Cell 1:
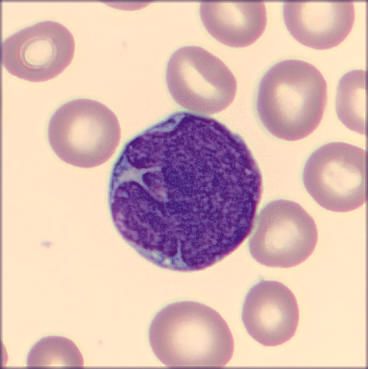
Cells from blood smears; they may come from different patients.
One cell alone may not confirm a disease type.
Lymphoblast.
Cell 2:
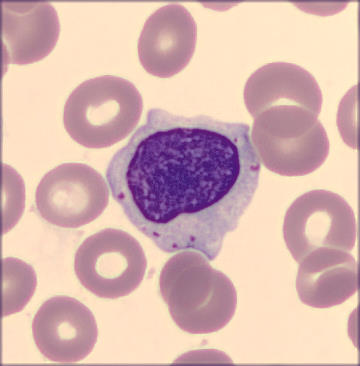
Large granular lymphocyte.
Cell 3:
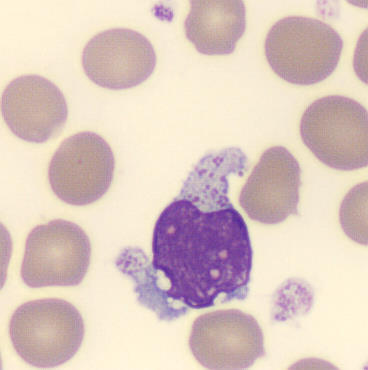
Large granular lymphocyte.